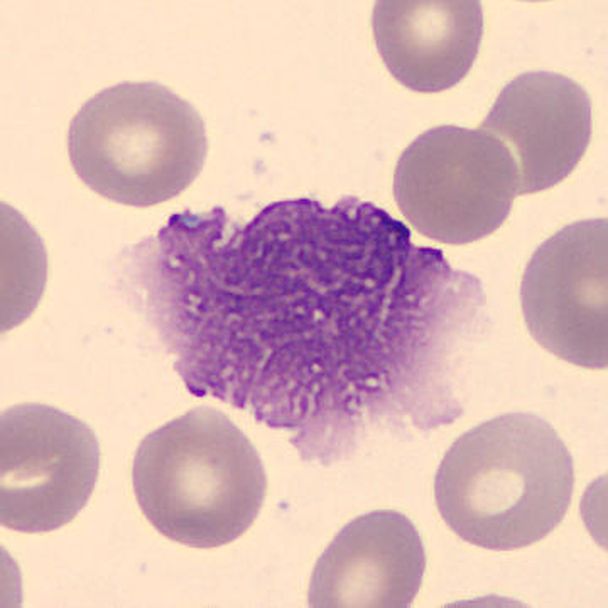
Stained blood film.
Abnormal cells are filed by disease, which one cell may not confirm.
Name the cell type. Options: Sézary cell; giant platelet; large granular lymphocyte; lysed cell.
The cell is a lysed cell.